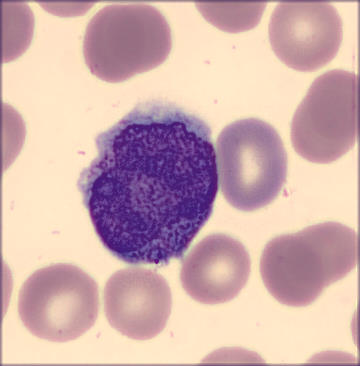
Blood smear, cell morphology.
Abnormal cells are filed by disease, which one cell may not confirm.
Acute promyelocytic leukemia (AML-M3) cell.